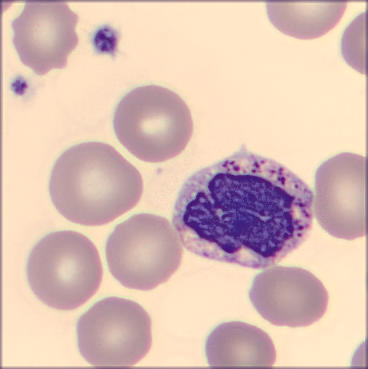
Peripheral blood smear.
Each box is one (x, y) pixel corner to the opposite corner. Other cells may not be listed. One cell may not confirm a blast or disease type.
Basophil: (171, 147) to (314, 271)